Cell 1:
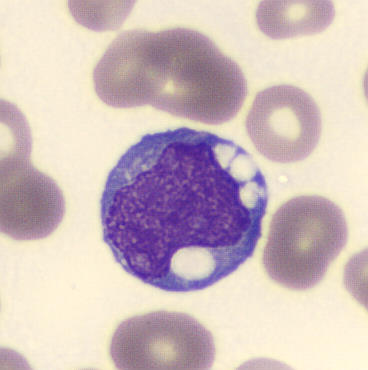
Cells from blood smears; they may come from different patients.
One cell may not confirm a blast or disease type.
Undifferentiated blast.
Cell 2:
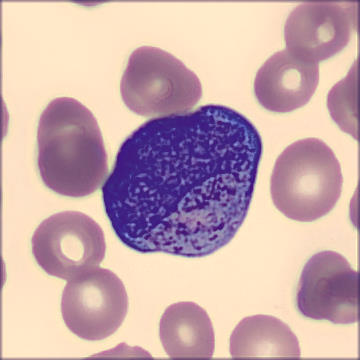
Acute promyelocytic leukemia (AML-M3) cell.
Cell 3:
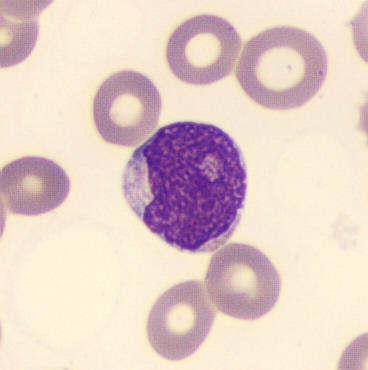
Undifferentiated blast.